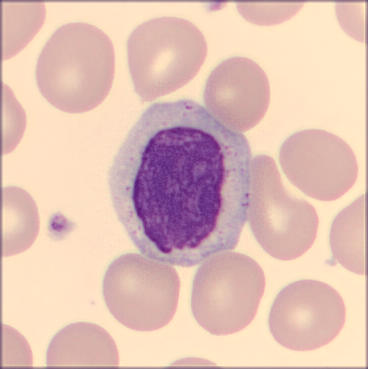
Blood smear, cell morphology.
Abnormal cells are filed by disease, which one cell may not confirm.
Cell type: large granular lymphocyte.